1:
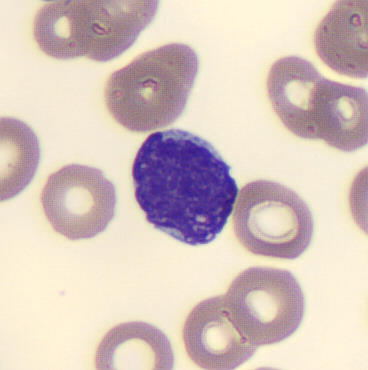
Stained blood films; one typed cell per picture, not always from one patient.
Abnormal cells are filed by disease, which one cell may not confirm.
Lymphoblast.
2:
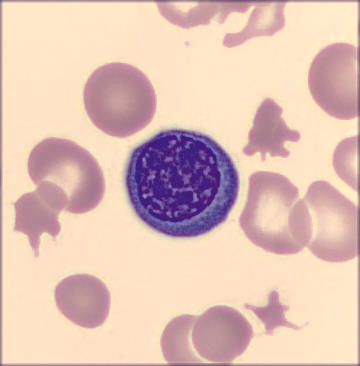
Erythroblast.
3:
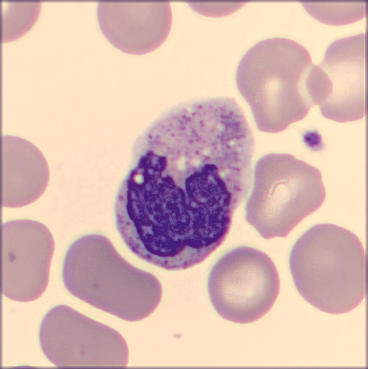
Neutrophil.
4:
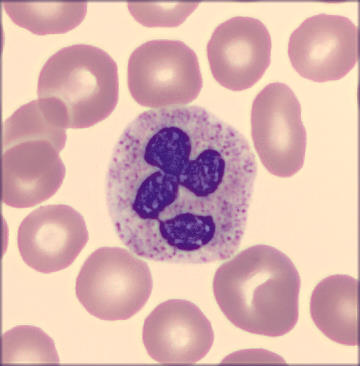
Neutrophil.
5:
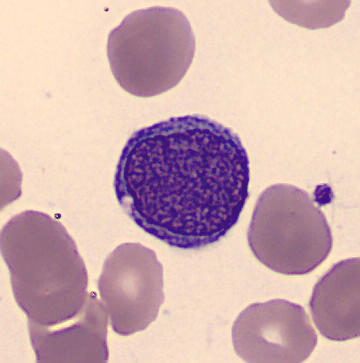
Monoblast.
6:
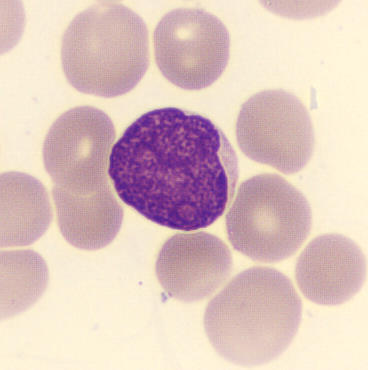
Myeloblast.